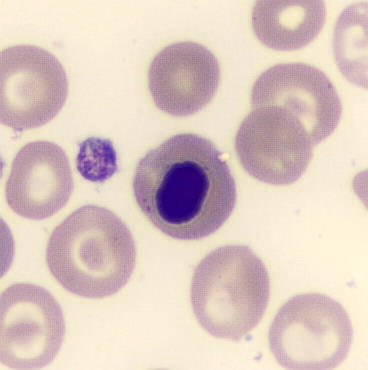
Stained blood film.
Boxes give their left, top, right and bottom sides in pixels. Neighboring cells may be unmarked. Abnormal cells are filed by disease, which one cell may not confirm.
Erythroblast: left=132, top=131, right=237, bottom=241